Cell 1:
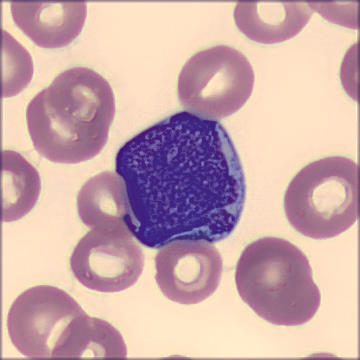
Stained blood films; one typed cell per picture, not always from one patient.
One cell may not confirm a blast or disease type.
Undifferentiated blast.
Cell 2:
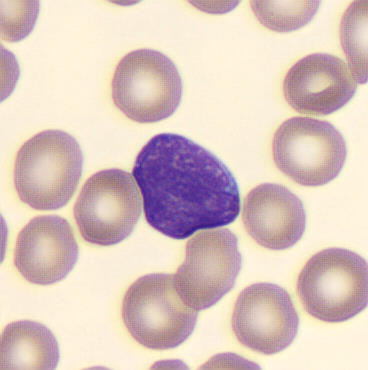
Lymphoblast.
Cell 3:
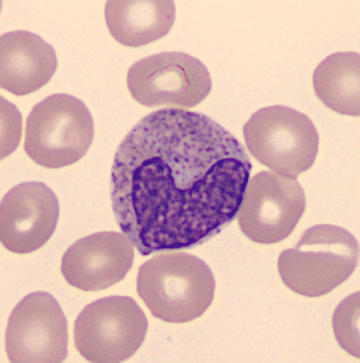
Metamyelocyte.
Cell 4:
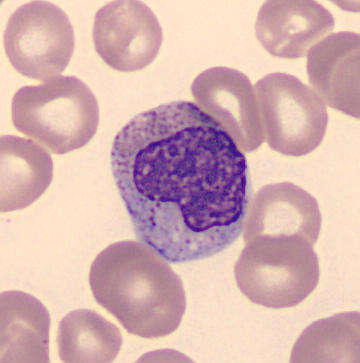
Myelocyte.
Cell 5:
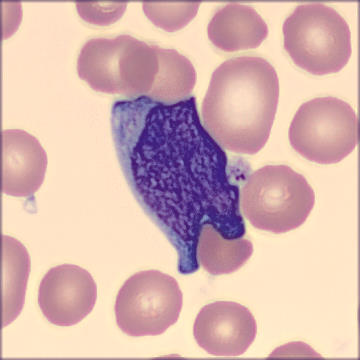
Lymphoblast.
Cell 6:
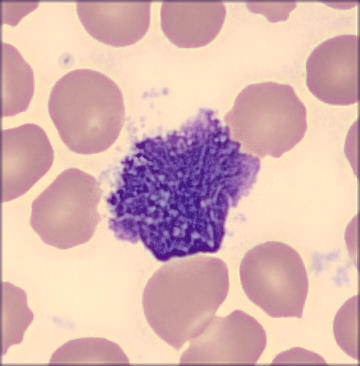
Lysed cell.